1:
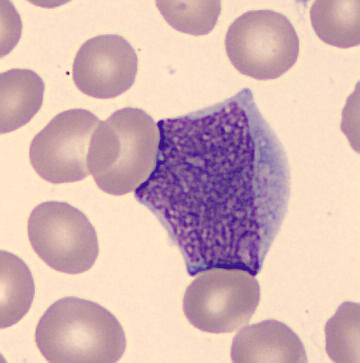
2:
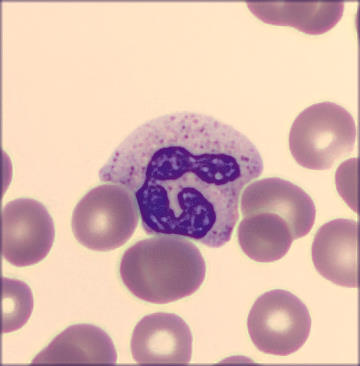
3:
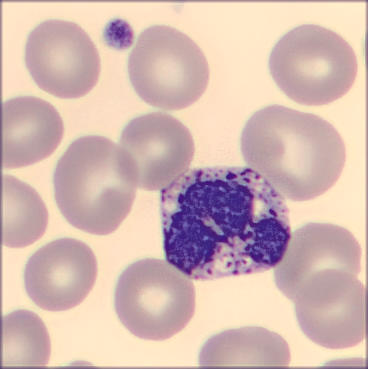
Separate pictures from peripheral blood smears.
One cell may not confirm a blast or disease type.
1: mantle cell lymphoma cell
2: neutrophil
3: basophil